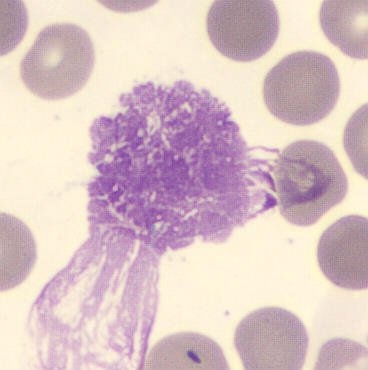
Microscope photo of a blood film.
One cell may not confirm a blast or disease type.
Lysed cell.